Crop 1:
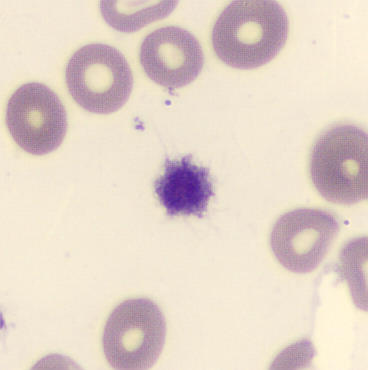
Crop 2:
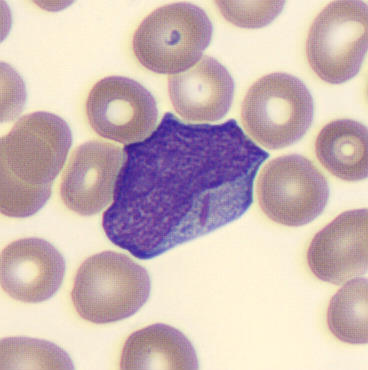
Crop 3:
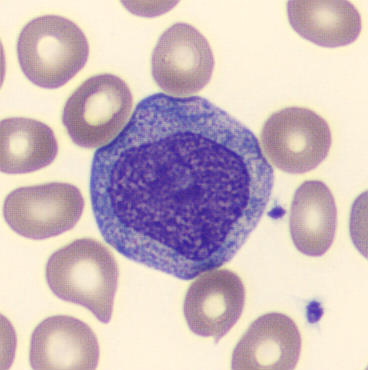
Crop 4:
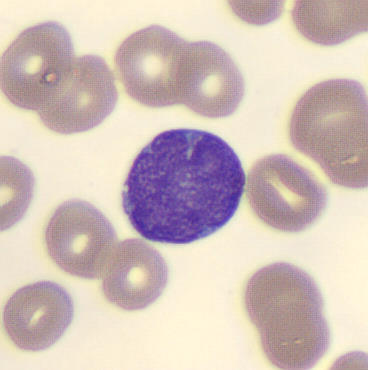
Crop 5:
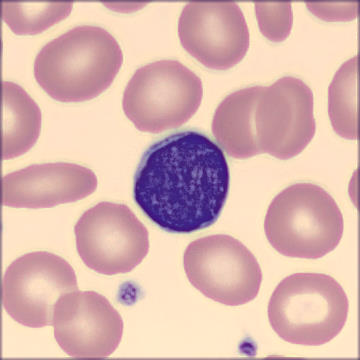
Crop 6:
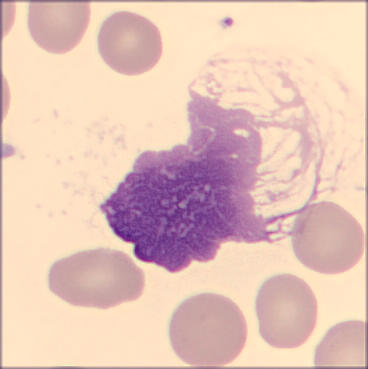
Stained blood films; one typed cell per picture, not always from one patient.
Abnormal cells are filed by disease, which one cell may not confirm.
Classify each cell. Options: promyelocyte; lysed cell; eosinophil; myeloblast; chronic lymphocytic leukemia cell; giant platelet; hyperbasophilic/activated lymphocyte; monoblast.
Crop 1: giant platelet
Crop 2: myeloblast
Crop 3: promyelocyte
Crop 4: myeloblast
Crop 5: chronic lymphocytic leukemia cell
Crop 6: lysed cell